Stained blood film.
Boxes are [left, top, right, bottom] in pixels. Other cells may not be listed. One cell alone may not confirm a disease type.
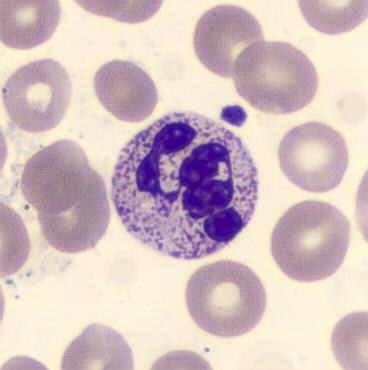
[109, 109, 262, 262]: neutrophil